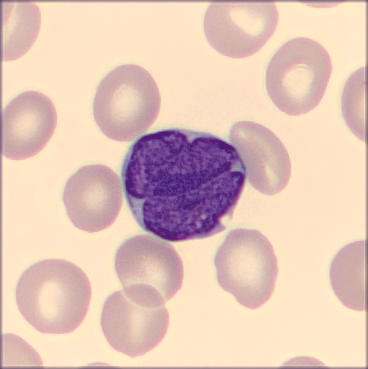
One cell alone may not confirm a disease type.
Blood smear, cell morphology.
Cell type: Sézary cell.